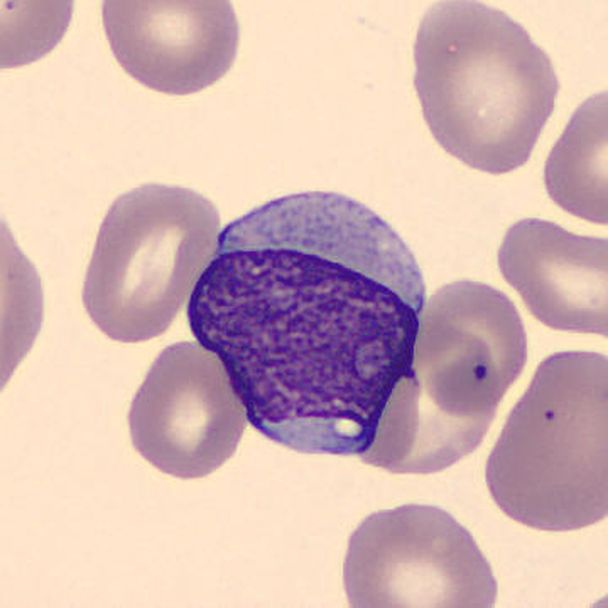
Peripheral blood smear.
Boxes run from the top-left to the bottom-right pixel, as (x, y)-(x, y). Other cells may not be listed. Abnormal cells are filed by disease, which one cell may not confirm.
(188, 190)-(428, 462): myeloblast